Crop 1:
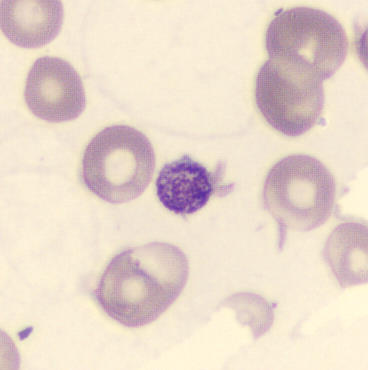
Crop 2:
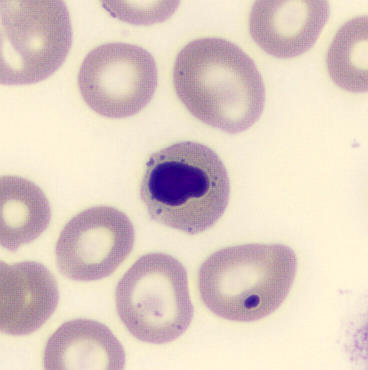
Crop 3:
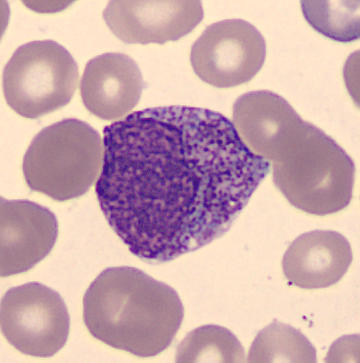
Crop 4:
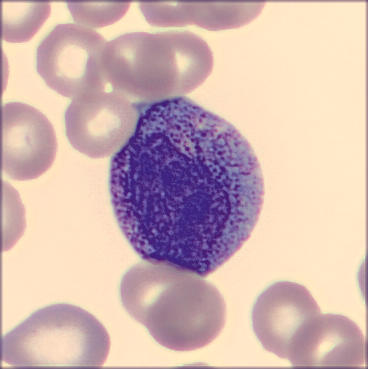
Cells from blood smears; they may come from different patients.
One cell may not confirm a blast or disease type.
Crop 1: giant platelet
Crop 2: erythroblast
Crop 3: promyelocyte
Crop 4: myelocyte